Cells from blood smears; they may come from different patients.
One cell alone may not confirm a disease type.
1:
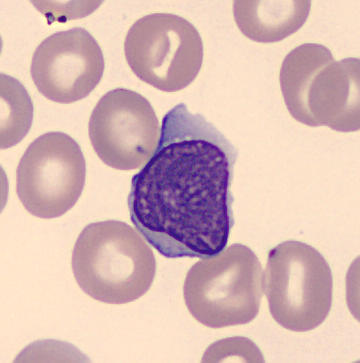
Hyperbasophilic/activated lymphocyte.
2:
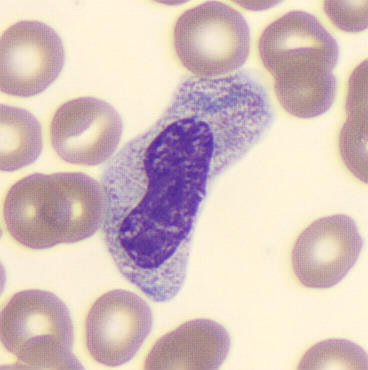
Metamyelocyte.
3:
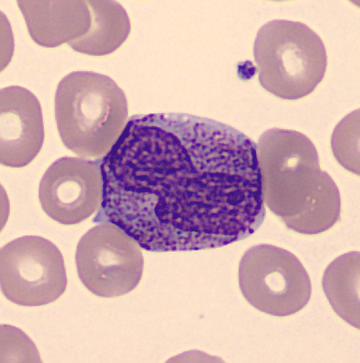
Metamyelocyte.
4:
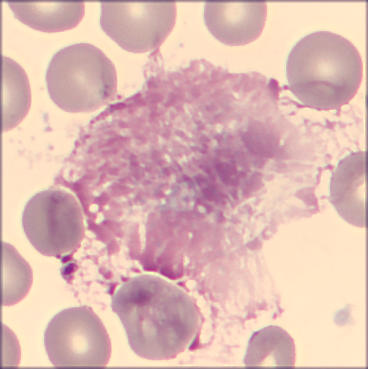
Lysed cell.
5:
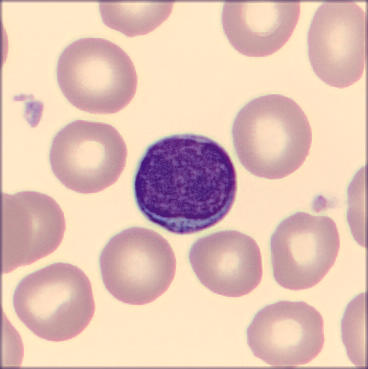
Lymphocyte.
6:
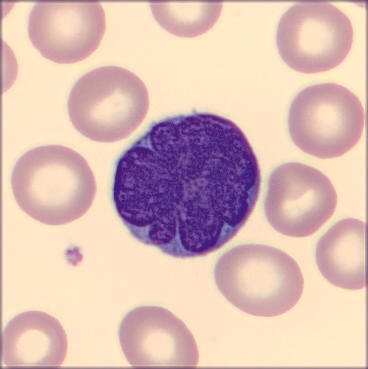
Sézary cell.